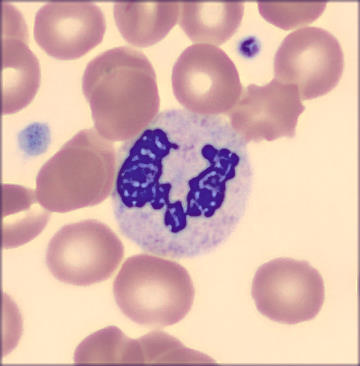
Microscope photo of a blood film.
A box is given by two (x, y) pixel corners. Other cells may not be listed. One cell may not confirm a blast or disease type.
(111, 107)-(254, 261): neutrophil